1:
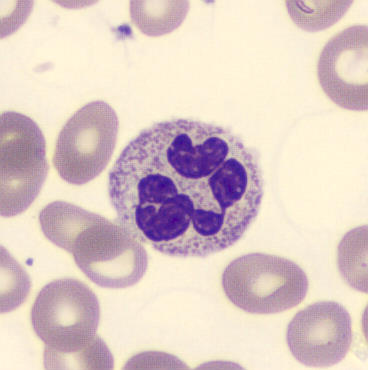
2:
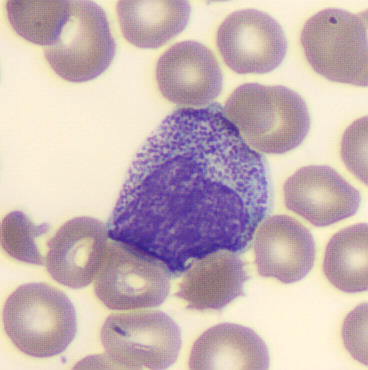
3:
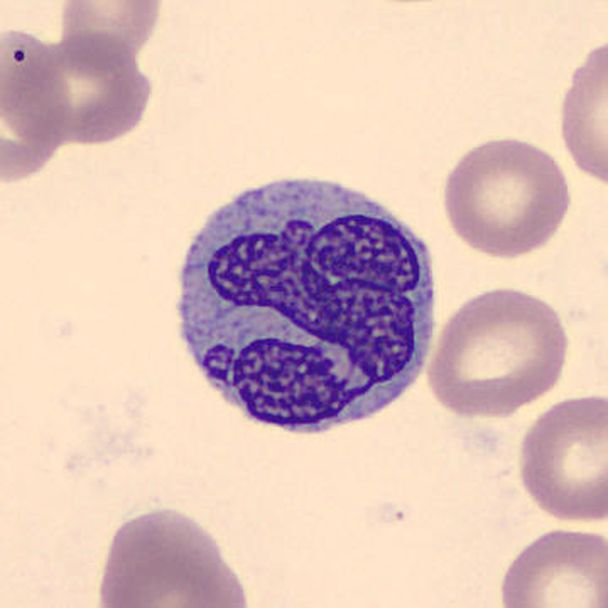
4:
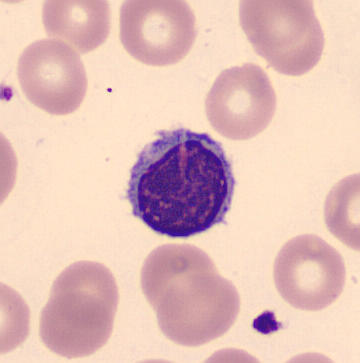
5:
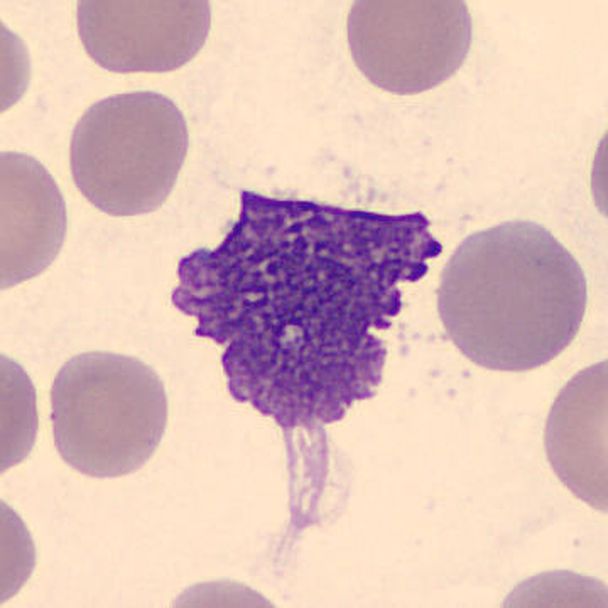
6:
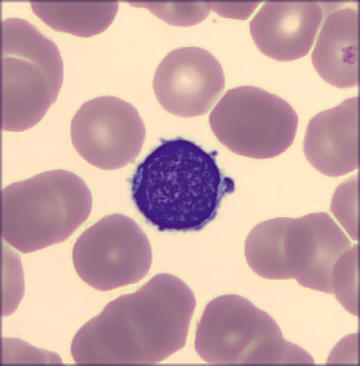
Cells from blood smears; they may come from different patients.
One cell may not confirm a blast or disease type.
1: neutrophil
2: promyelocyte
3: monocyte
4: marginal zone lymphoma cell
5: lysed cell
6: lymphocyte